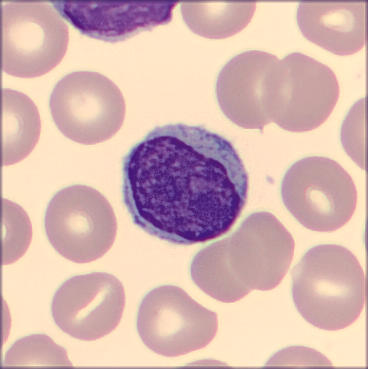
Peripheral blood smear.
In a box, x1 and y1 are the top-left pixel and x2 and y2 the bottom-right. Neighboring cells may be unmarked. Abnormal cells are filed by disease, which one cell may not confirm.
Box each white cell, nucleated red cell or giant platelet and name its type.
Chronic lymphocytic leukemia cell: x1=40 y1=0 x2=187 y2=44
Chronic lymphocytic leukemia cell: x1=121 y1=121 x2=249 y2=246